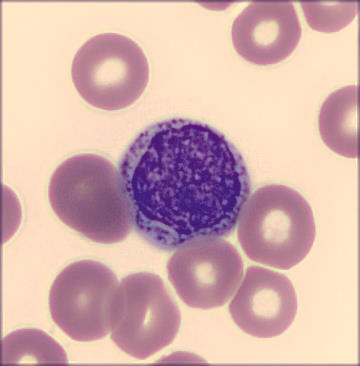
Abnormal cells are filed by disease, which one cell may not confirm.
Microscope photo of a blood film.
The cell is a myelocyte.